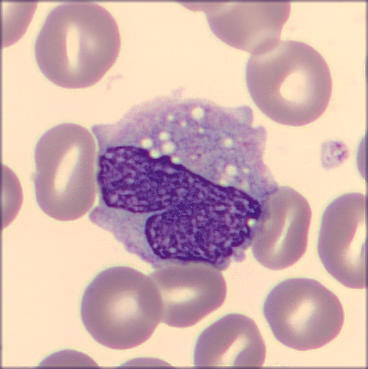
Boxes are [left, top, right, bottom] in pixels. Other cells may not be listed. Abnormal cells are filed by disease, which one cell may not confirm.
Blood smear, cell morphology.
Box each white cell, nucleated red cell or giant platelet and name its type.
Monocyte: [87, 92, 276, 280]